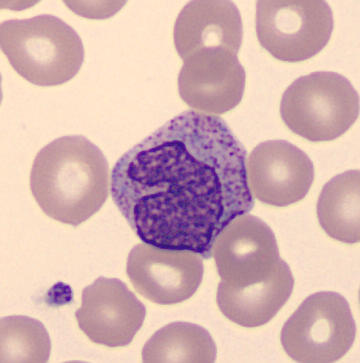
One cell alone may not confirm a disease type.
Microscope photo of a blood film.
Metamyelocyte.